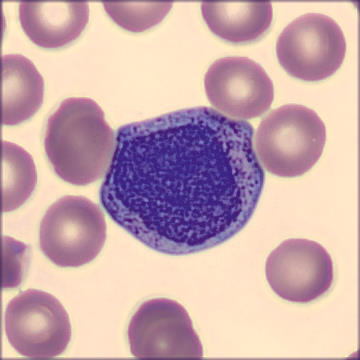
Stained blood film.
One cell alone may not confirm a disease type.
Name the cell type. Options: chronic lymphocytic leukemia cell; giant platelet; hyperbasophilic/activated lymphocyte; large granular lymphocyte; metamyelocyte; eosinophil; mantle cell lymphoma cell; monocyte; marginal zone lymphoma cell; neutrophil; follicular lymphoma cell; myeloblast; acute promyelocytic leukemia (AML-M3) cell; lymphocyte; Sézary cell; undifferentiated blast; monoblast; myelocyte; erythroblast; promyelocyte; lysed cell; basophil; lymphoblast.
Acute promyelocytic leukemia (AML-M3) cell.